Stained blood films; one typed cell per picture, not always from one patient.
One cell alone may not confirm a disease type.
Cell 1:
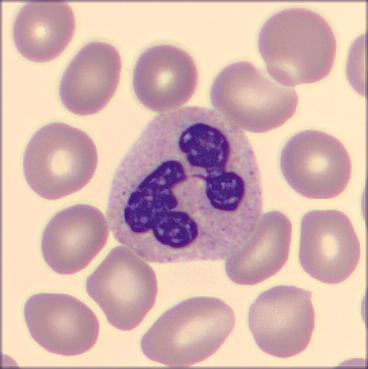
Neutrophil.
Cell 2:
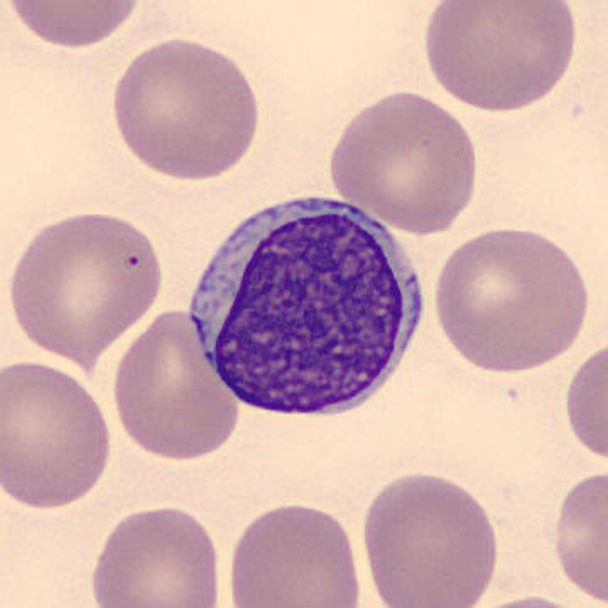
Marginal zone lymphoma cell.
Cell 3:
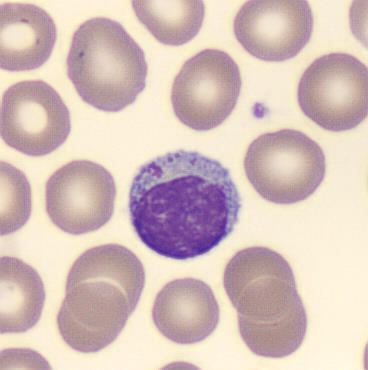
Large granular lymphocyte.
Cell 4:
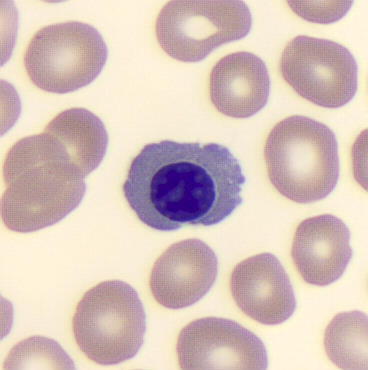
Erythroblast.
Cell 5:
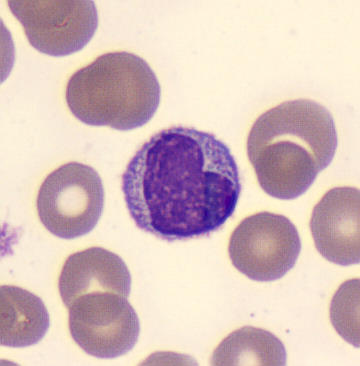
Lymphocyte.
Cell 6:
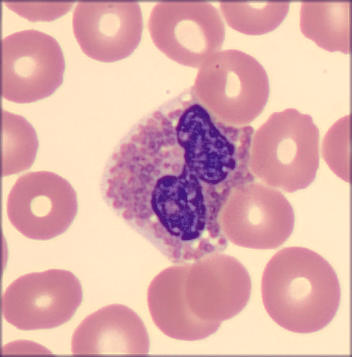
Eosinophil.